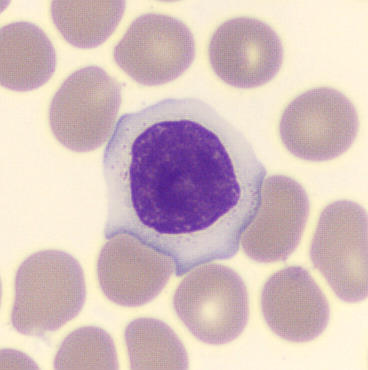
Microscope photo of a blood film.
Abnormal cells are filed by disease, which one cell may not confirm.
Hyperbasophilic/activated lymphocyte.